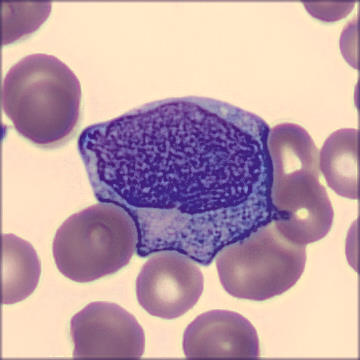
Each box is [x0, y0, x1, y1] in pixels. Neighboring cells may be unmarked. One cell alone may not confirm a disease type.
Peripheral blood smear.
Acute promyelocytic leukemia (AML-M3) cell: [77, 92, 279, 270]